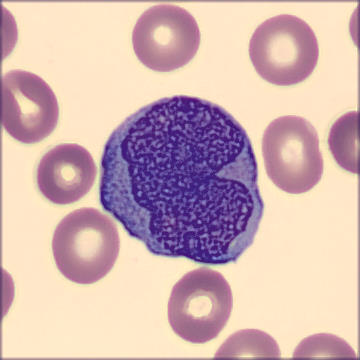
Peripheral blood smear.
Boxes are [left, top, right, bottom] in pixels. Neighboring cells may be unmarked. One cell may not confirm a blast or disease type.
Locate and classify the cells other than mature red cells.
Acute promyelocytic leukemia (AML-M3) cell: [96, 94, 267, 266]